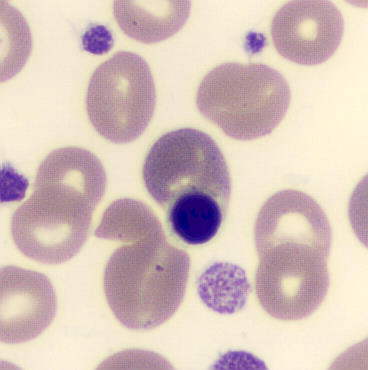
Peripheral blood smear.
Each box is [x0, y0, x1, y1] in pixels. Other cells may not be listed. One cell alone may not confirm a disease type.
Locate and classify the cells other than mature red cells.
Erythroblast: [167, 195, 227, 247]